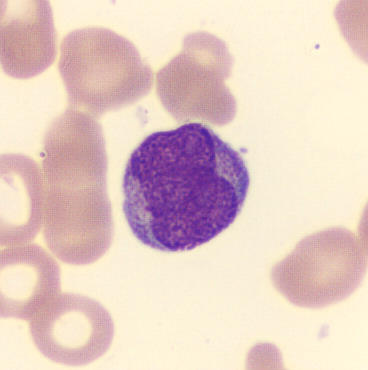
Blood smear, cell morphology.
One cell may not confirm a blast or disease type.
This is an acute promyelocytic leukemia (AML-M3) cell.